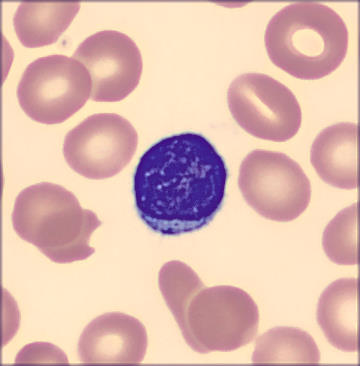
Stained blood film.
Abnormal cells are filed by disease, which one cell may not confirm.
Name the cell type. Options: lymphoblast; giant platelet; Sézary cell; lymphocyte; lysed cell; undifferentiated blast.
Lymphocyte.